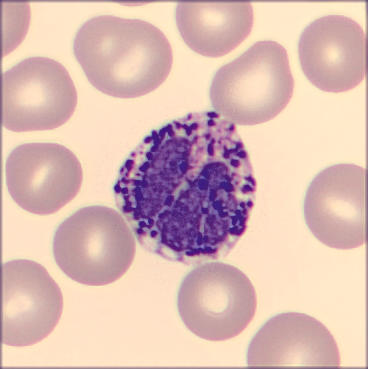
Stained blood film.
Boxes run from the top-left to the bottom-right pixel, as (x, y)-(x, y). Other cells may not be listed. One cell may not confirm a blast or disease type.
(113, 109)-(257, 266): basophil